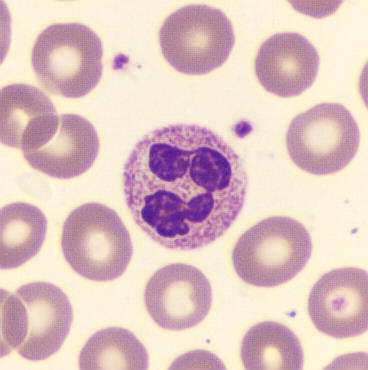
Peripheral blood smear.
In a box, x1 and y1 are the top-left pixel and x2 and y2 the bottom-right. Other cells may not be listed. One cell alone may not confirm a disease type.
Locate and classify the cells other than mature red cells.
Neutrophil: x1=120 y1=121 x2=250 y2=252